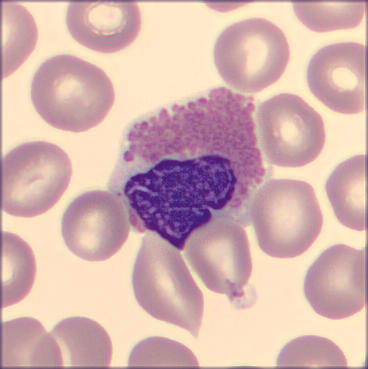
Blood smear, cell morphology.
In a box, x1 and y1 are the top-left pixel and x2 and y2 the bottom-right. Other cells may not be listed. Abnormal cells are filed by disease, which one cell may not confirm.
Eosinophil: x1=107 y1=86 x2=263 y2=250